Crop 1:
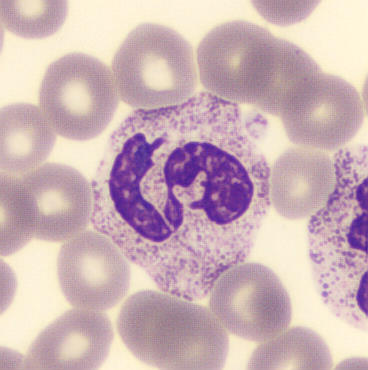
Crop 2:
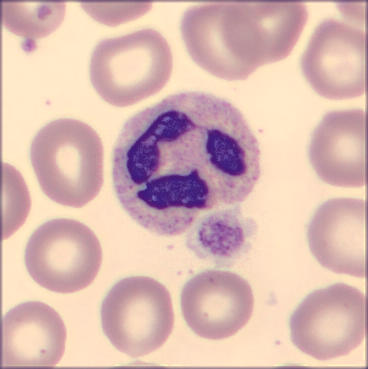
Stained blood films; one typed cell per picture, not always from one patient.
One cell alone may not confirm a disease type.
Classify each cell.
Crop 1: neutrophil
Crop 2: neutrophil